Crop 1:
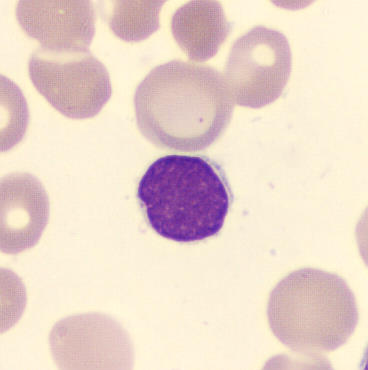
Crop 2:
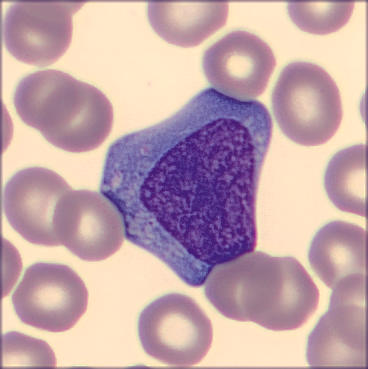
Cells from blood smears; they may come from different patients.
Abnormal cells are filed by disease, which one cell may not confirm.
Crop 1: follicular lymphoma cell
Crop 2: hyperbasophilic/activated lymphocyte